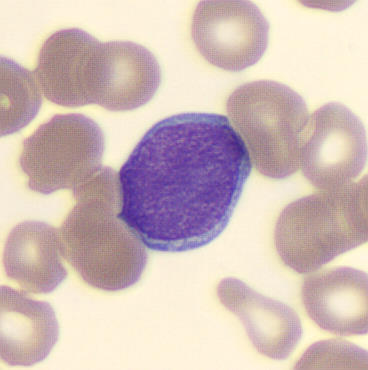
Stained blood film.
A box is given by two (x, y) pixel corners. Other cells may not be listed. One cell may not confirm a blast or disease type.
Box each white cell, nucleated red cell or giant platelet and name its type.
Undifferentiated blast: (115, 107)-(254, 254)